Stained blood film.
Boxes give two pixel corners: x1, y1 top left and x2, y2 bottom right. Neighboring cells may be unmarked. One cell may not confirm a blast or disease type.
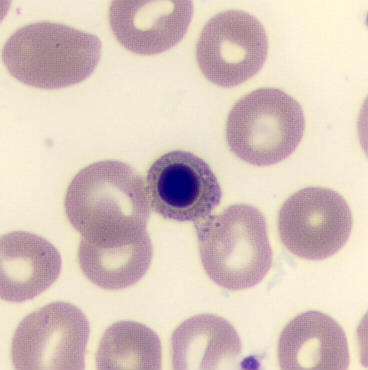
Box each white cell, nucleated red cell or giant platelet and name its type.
Erythroblast: x1=143 y1=149 x2=222 y2=222